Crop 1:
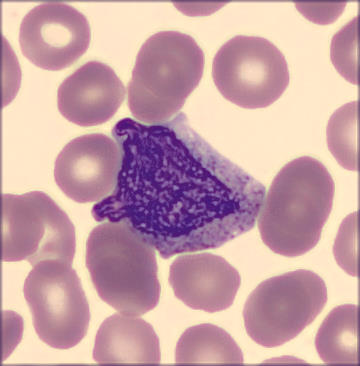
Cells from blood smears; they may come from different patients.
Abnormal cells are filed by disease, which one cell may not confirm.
Myelocyte.
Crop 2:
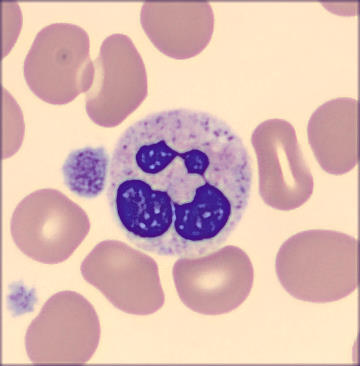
Neutrophil.